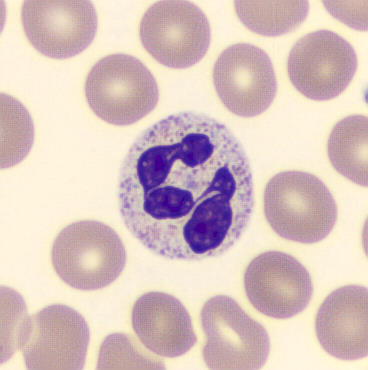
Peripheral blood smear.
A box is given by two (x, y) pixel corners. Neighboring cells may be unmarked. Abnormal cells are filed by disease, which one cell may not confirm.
Neutrophil: (116, 109)-(258, 263)